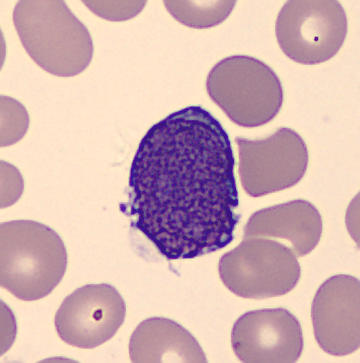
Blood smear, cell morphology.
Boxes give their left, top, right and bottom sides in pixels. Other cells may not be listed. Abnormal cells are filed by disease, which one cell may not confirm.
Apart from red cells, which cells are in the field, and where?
Myeloblast: left=123, top=105, right=240, bottom=262